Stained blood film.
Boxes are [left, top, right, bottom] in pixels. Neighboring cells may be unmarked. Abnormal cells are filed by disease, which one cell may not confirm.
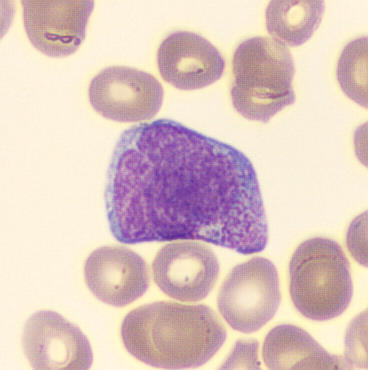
[99, 112, 270, 256]: acute promyelocytic leukemia (AML-M3) cell